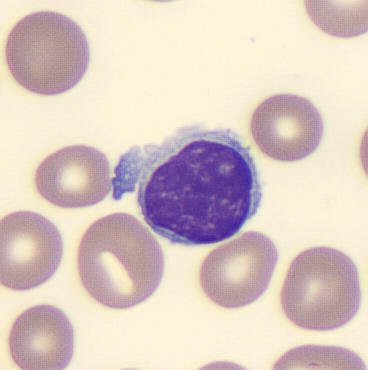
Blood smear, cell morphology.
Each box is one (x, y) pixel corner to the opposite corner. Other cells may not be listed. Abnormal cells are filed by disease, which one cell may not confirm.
(113, 122) to (264, 249): chronic lymphocytic leukemia cell